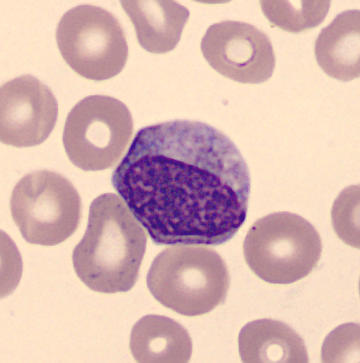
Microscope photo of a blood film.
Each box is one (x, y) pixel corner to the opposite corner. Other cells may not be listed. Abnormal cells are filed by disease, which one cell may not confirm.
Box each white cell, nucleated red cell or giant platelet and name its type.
Myelocyte: (111, 117) to (253, 249)